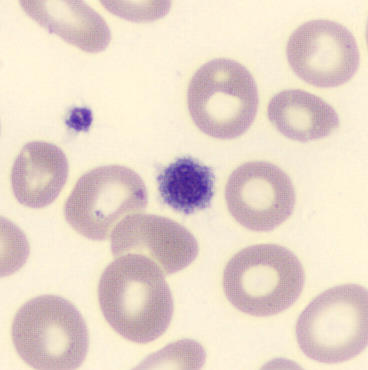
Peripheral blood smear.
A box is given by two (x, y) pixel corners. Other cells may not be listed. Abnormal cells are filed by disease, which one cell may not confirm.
(134, 149)-(211, 226): giant platelet